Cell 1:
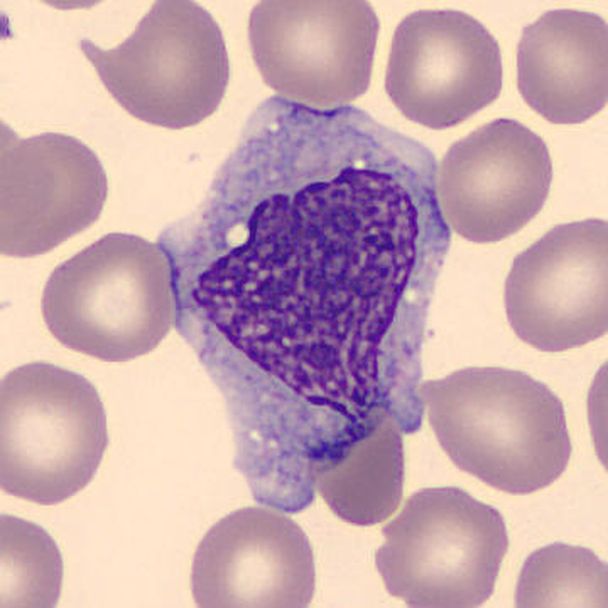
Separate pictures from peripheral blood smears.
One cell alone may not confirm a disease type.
Monocyte.
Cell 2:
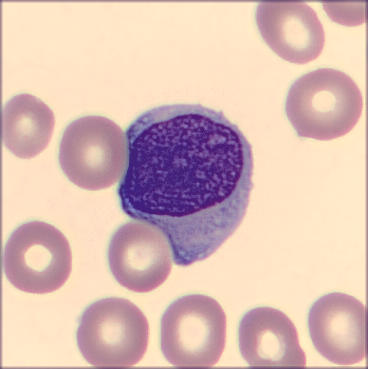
Undifferentiated blast.
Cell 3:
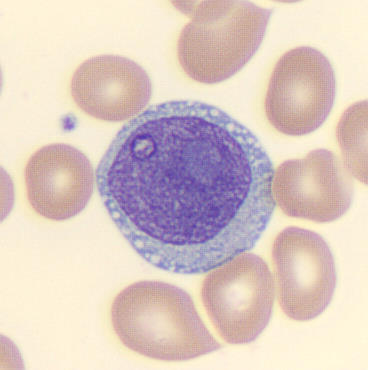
Mantle cell lymphoma cell.
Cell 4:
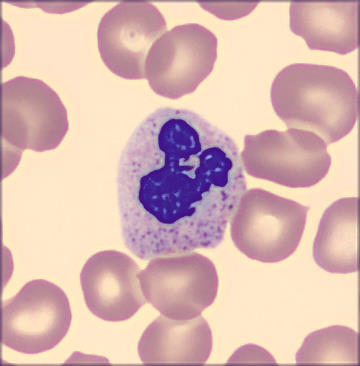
Neutrophil.
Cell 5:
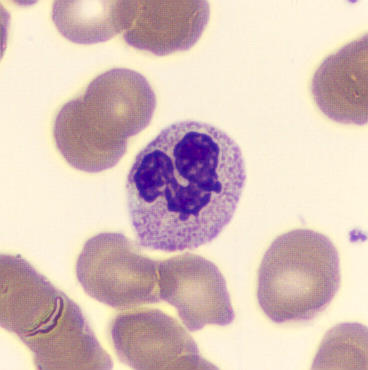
Neutrophil.
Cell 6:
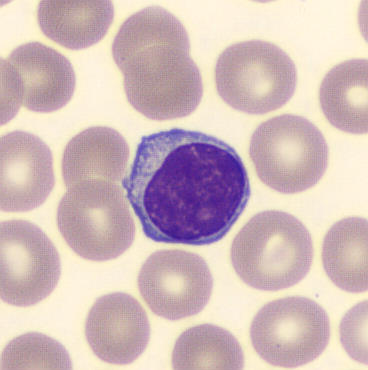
Lymphocyte.